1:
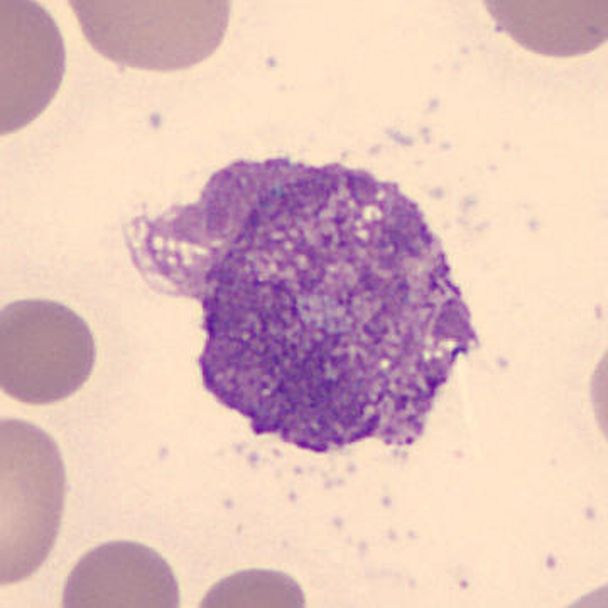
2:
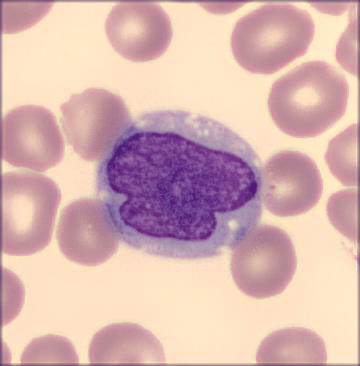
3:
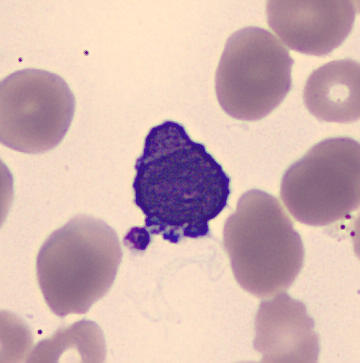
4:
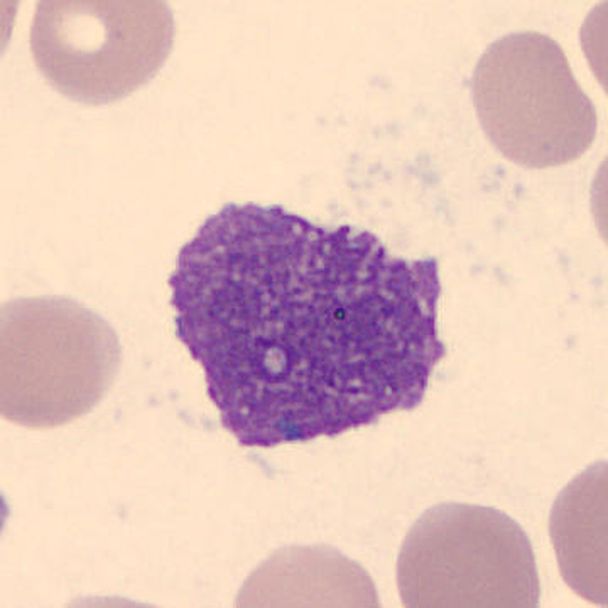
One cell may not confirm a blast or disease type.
Stained blood films; one typed cell per picture, not always from one patient.
1: lysed cell
2: monocyte
3: acute promyelocytic leukemia (AML-M3) cell
4: lysed cell